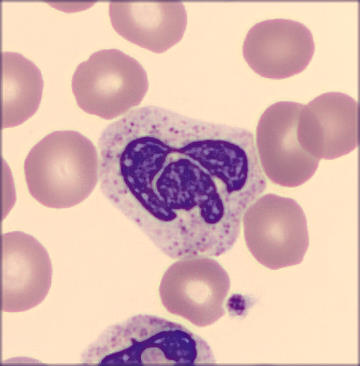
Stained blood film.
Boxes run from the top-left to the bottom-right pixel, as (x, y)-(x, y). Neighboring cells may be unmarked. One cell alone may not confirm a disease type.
Neutrophil: (98, 103)-(264, 259)